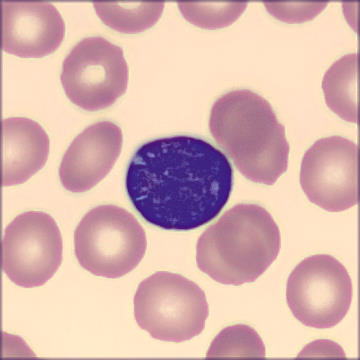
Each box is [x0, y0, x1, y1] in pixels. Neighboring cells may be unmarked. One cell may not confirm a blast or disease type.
Stained blood film.
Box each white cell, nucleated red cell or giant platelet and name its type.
Undifferentiated blast: [124, 132, 234, 232]